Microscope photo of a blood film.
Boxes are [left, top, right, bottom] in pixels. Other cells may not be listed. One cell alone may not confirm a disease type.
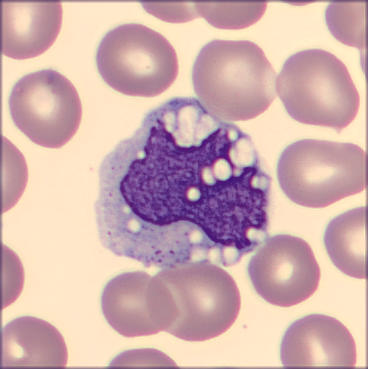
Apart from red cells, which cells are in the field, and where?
Monocyte: [91, 96, 275, 277]